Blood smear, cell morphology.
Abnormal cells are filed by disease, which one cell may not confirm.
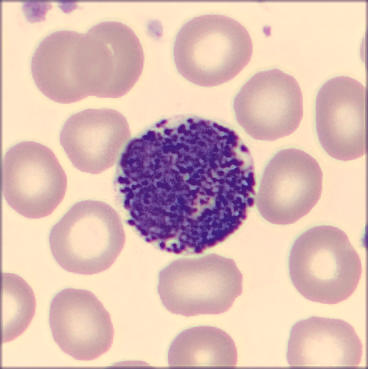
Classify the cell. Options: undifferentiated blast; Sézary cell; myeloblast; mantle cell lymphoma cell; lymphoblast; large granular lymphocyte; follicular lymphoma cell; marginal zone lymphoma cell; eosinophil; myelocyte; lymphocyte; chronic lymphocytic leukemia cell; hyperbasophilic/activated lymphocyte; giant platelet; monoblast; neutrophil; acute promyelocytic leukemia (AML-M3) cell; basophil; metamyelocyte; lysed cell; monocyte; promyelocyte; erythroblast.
The cell is a basophil.